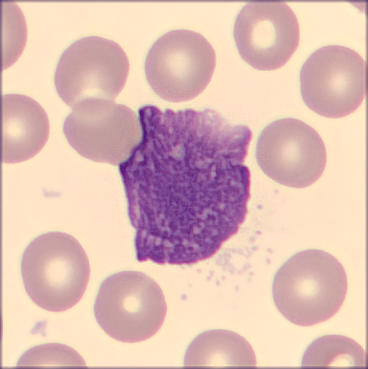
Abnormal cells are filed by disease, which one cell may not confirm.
Peripheral blood smear.
This is a lysed cell.